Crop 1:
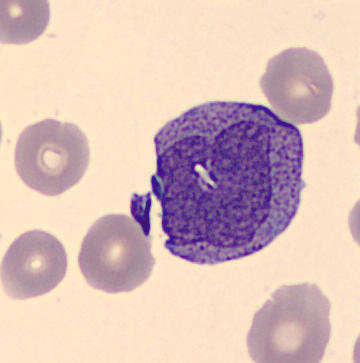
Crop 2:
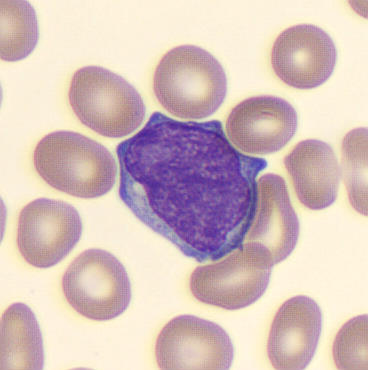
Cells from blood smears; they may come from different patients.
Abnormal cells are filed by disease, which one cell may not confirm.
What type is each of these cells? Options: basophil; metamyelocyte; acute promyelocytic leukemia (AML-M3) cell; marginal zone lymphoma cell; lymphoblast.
Crop 1: acute promyelocytic leukemia (AML-M3) cell
Crop 2: lymphoblast